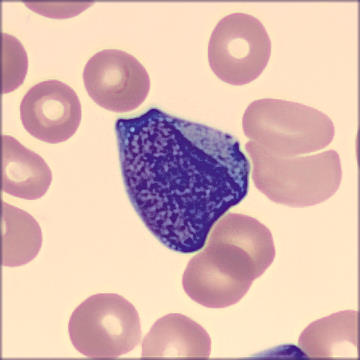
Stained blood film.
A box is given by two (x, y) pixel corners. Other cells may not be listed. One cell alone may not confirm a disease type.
Lymphoblast: (113, 103)-(250, 253)